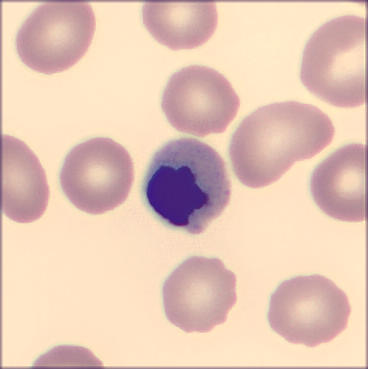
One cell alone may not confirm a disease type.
Microscope photo of a blood film.
The cell is an erythroblast.